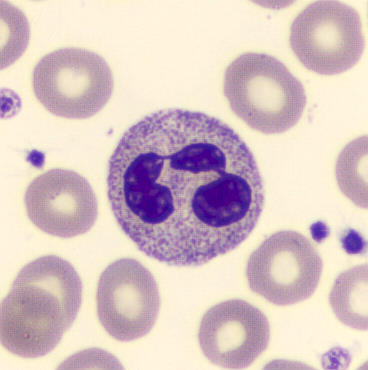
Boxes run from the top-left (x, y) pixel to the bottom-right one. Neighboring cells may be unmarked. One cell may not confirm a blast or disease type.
Peripheral blood smear.
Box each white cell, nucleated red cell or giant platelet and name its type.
Neutrophil: (104, 106) to (266, 269)